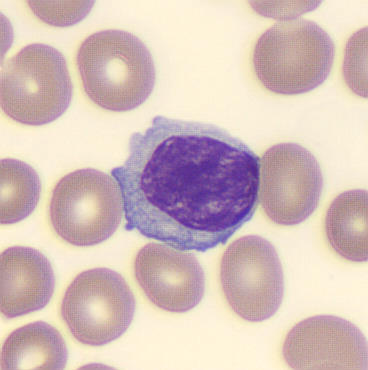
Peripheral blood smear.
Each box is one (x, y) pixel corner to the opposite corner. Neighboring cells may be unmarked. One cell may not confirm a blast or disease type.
Chronic lymphocytic leukemia cell: (110, 112) to (263, 253)